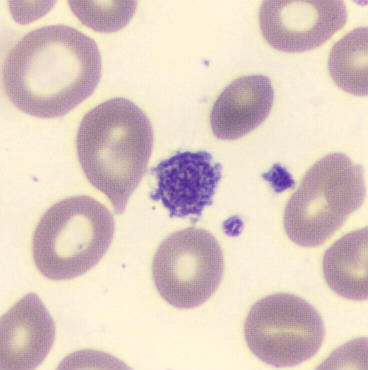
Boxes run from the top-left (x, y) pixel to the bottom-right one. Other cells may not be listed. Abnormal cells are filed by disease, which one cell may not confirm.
Microscope photo of a blood film.
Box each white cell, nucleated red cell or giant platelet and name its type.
Giant platelet: (150, 148) to (223, 219)